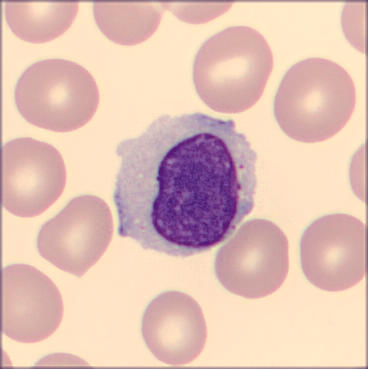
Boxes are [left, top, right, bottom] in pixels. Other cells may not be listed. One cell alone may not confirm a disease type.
Peripheral blood smear.
Lymphocyte: [112, 110, 257, 260]